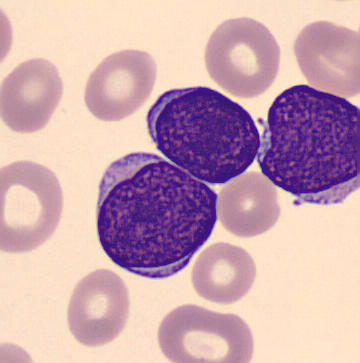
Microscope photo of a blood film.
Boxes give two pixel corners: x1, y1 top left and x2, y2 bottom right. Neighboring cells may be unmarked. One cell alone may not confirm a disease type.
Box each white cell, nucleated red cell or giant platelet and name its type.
3 cells are marked: lymphoblast (3).
Lymphoblast: x1=95 y1=151 x2=216 y2=279
Lymphoblast: x1=146 y1=84 x2=258 y2=184
Lymphoblast: x1=259 y1=84 x2=358 y2=207